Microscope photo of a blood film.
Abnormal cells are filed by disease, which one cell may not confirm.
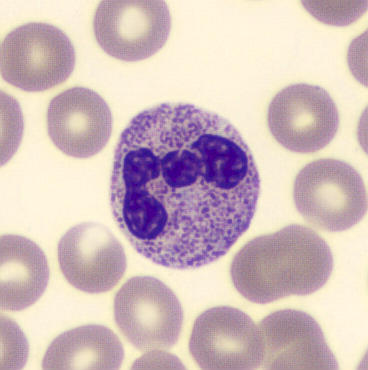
Neutrophil.